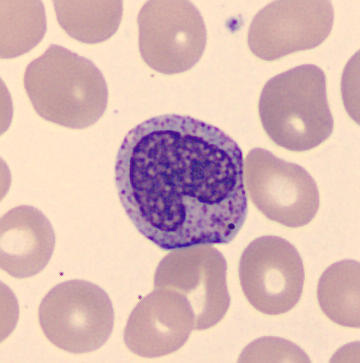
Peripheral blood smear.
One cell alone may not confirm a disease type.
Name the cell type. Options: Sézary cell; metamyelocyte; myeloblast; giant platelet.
The cell is a metamyelocyte.